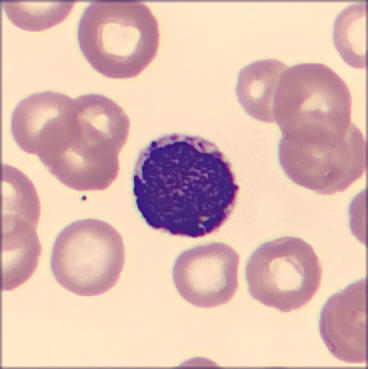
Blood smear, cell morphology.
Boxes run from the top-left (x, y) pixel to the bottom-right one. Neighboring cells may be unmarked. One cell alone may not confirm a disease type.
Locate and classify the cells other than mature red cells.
Basophil: (129, 130) to (238, 239)